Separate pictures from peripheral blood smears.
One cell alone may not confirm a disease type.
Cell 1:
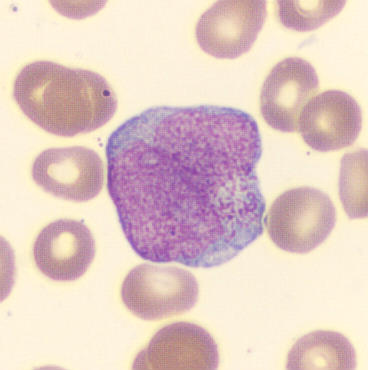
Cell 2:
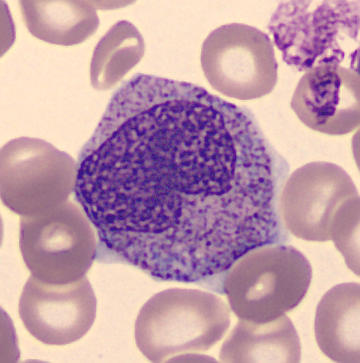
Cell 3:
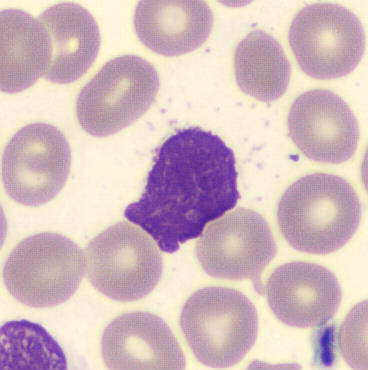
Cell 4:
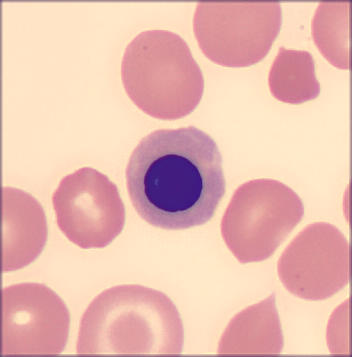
Cell 1: acute promyelocytic leukemia (AML-M3) cell
Cell 2: promyelocyte
Cell 3: lysed cell
Cell 4: erythroblast